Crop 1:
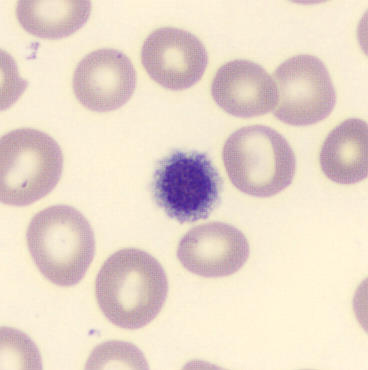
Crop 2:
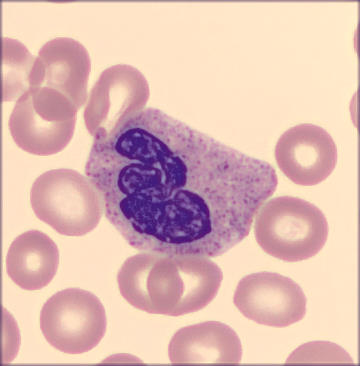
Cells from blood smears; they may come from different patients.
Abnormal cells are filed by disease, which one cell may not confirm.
Crop 1: giant platelet
Crop 2: neutrophil